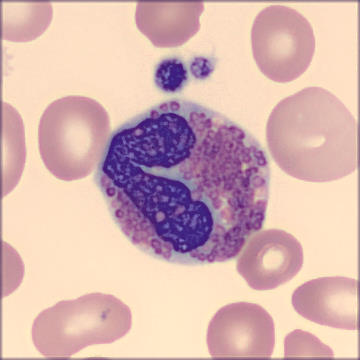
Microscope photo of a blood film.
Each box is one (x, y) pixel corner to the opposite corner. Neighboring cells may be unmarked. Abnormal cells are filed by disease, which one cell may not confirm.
(94, 96) to (271, 269): eosinophil